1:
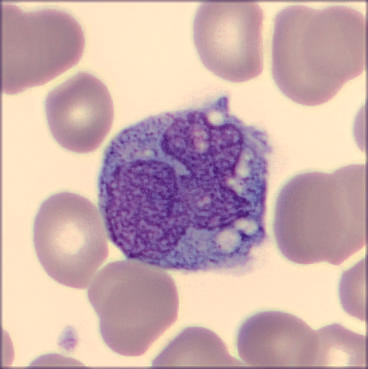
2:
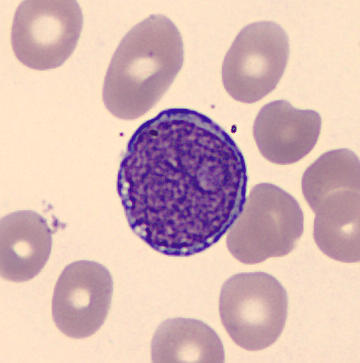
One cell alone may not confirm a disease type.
Separate pictures from peripheral blood smears.
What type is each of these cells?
1: monocyte
2: lymphoblast